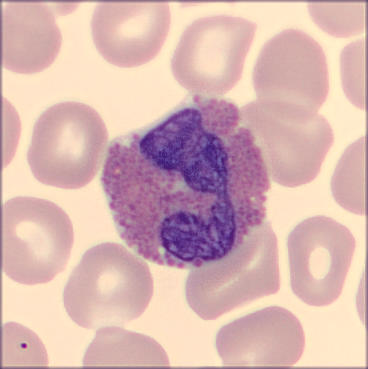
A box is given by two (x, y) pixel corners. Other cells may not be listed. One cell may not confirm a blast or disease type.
Blood smear, cell morphology.
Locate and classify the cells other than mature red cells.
Eosinophil: (100, 96)-(270, 271)